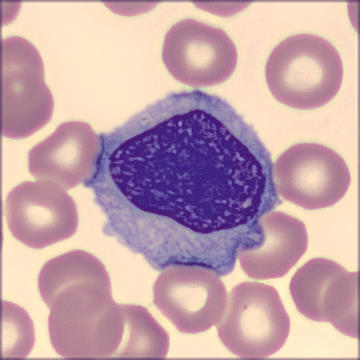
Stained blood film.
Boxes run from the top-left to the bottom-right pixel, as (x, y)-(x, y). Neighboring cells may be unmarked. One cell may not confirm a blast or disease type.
Hyperbasophilic/activated lymphocyte: (91, 87)-(274, 279)